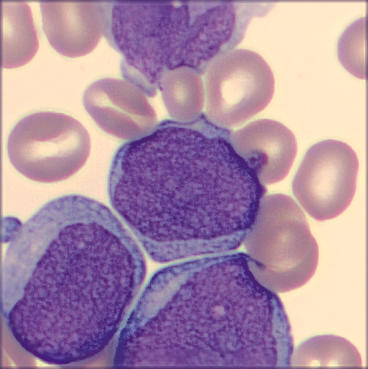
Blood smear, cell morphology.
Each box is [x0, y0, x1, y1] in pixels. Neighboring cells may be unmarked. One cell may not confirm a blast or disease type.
4 cells are marked: monoblast (3) and monocyte (1).
Monoblast: [0, 184, 117, 369]
Monoblast: [103, 115, 265, 266]
Monocyte: [120, 0, 234, 92]
Monoblast: [125, 263, 290, 369]